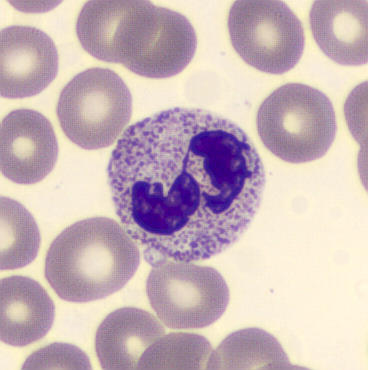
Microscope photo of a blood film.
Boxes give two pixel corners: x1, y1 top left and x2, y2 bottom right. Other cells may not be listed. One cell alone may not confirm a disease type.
Neutrophil: x1=104 y1=105 x2=269 y2=265